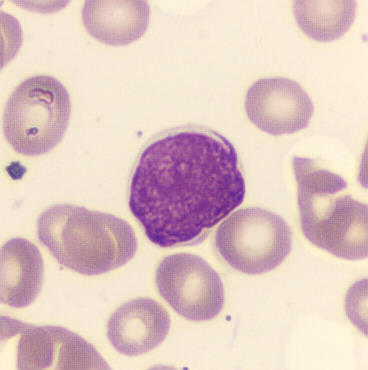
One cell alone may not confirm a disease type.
Microscope photo of a blood film.
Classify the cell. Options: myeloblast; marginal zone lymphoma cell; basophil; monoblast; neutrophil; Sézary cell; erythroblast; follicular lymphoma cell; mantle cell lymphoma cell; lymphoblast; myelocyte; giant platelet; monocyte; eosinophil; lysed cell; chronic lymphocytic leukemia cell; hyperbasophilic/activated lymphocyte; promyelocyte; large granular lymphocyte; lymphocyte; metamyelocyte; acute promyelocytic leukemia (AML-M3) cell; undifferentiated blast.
This is a lymphoblast.